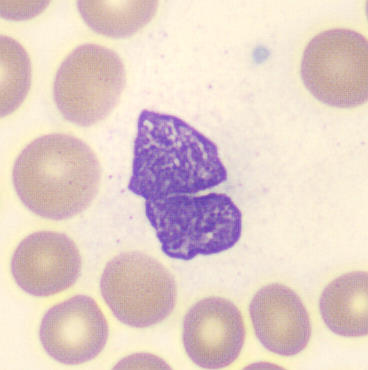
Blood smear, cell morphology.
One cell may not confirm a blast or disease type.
Lysed cell.